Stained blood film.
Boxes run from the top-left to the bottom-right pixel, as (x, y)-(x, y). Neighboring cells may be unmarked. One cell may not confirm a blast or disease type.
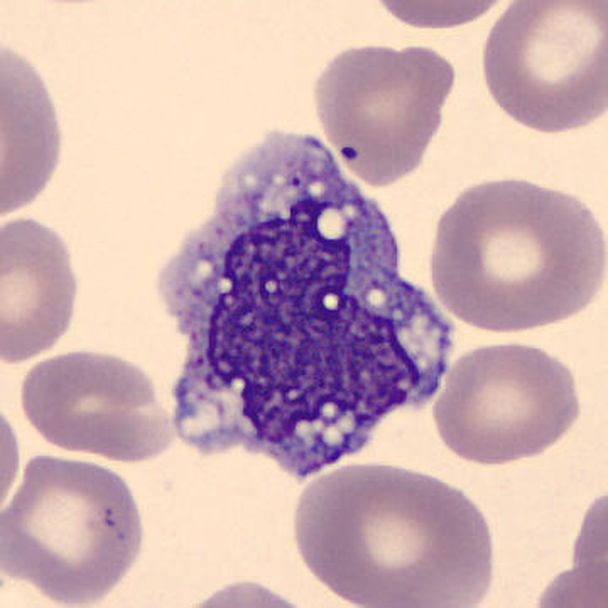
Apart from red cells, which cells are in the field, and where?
Monocyte: (163, 135)-(448, 481)